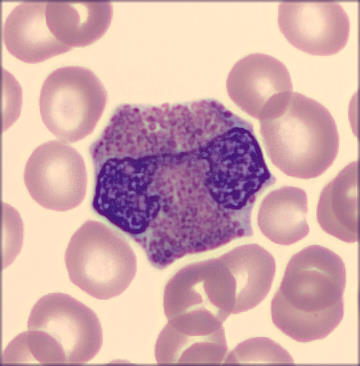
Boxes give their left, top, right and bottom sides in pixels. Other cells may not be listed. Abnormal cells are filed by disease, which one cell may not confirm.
Peripheral blood smear.
left=88, top=97, right=267, bottom=268: eosinophil